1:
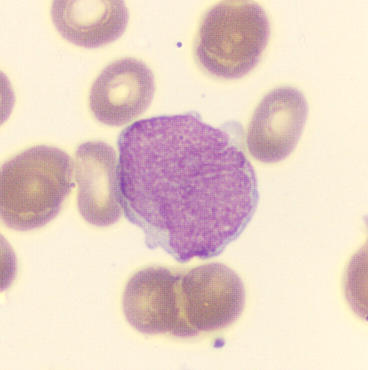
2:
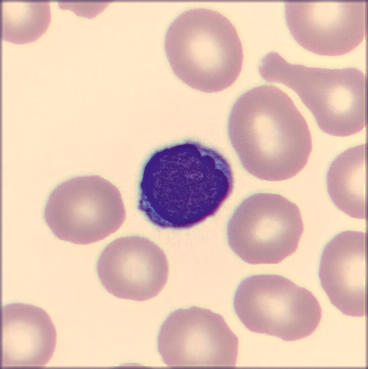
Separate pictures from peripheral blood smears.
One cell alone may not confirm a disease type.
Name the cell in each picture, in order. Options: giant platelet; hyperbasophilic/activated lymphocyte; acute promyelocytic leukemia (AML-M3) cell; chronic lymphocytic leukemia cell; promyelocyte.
1: acute promyelocytic leukemia (AML-M3) cell
2: chronic lymphocytic leukemia cell